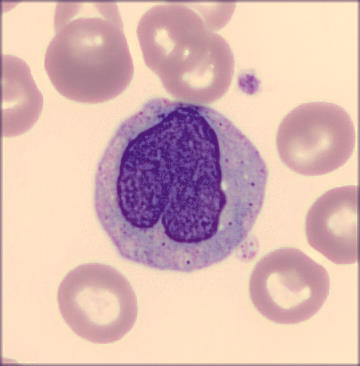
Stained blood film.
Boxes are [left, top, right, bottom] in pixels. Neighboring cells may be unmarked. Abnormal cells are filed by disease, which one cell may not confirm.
Monocyte: [89, 96, 267, 274]